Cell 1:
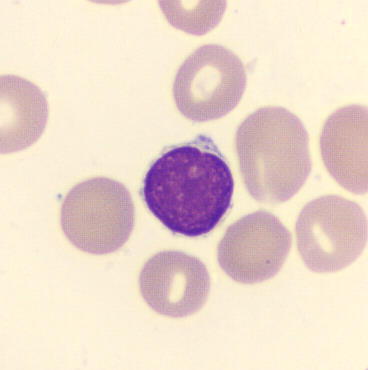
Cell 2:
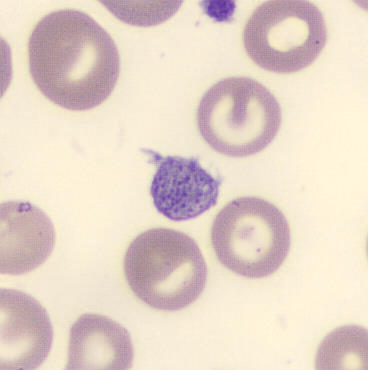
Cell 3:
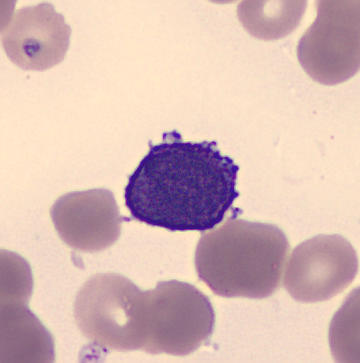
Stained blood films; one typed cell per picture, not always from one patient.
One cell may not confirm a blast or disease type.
Cell 1: follicular lymphoma cell
Cell 2: giant platelet
Cell 3: acute promyelocytic leukemia (AML-M3) cell